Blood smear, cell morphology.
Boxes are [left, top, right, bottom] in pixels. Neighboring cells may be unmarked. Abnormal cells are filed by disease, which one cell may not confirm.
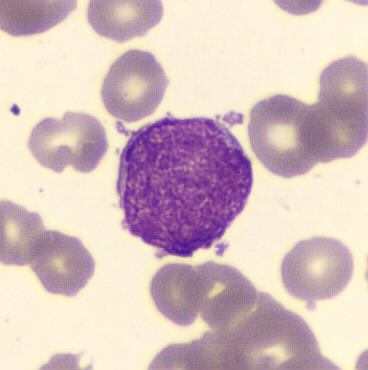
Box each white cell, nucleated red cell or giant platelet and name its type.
Acute promyelocytic leukemia (AML-M3) cell: [113, 113, 254, 259]